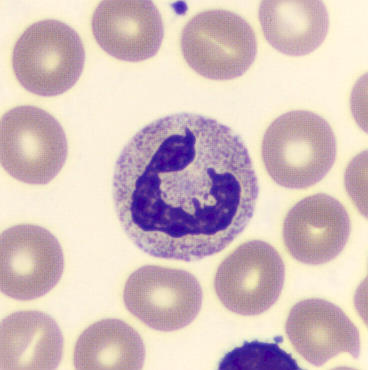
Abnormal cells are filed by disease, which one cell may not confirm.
Stained blood film.
The cell is a neutrophil.